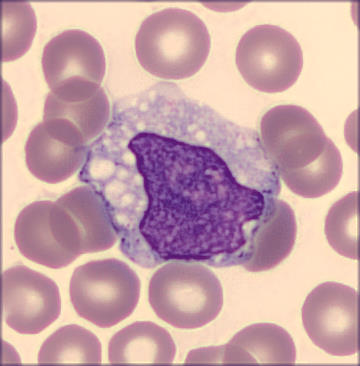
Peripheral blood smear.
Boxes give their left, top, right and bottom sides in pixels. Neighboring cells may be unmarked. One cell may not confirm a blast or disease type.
left=87, top=83, right=282, bottom=272: monocyte